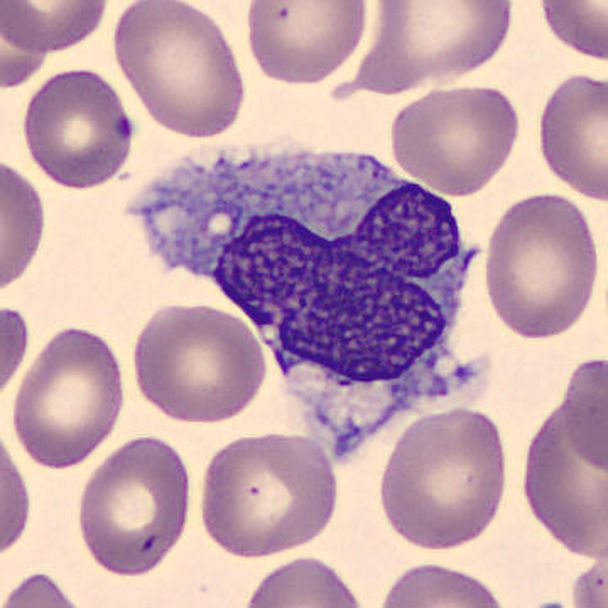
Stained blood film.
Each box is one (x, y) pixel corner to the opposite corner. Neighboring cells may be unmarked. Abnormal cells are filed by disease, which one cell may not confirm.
Monocyte: (139, 140) to (476, 458)